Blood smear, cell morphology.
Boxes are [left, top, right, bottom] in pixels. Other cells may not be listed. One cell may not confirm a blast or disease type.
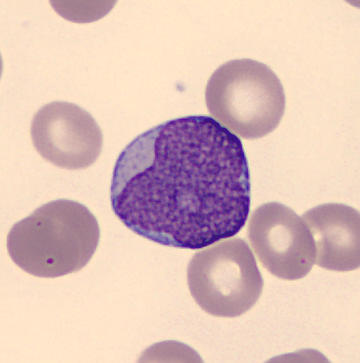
Myeloblast: [107, 114, 252, 252]